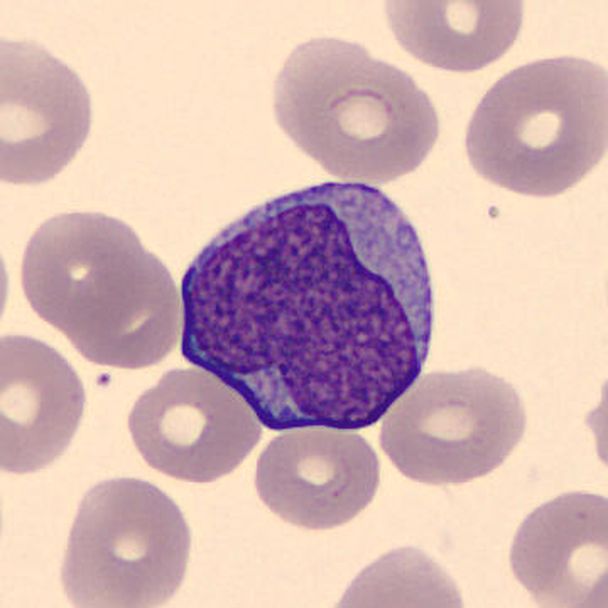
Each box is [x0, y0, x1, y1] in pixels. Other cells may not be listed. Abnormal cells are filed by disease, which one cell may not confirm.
Stained blood film.
[177, 179, 441, 432]: myeloblast